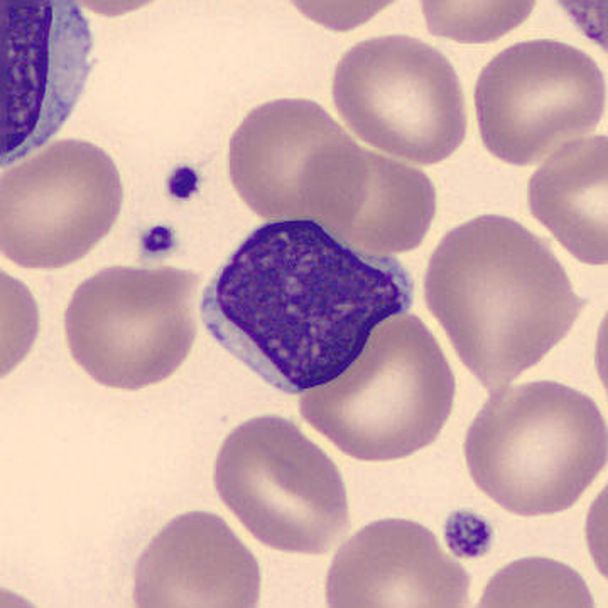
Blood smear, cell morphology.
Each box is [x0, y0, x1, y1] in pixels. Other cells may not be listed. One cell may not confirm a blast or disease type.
Chronic lymphocytic leukemia cell: [203, 218, 412, 396]